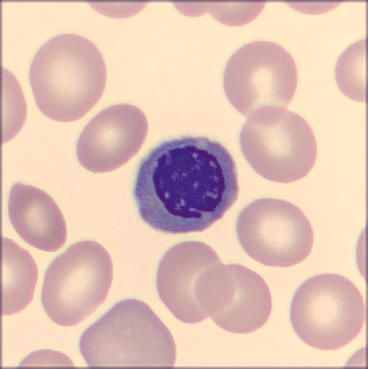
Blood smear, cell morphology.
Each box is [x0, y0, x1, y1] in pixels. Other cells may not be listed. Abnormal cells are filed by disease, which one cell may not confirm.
Erythroblast: [132, 132, 239, 235]